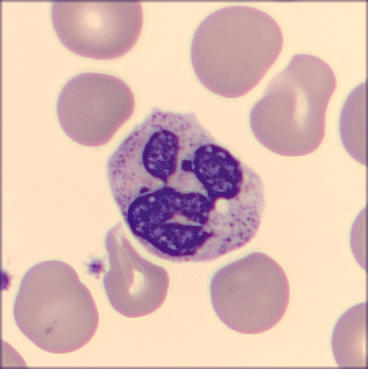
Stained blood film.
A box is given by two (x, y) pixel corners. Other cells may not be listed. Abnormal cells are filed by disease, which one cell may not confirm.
Neutrophil: (105, 109)-(263, 264)